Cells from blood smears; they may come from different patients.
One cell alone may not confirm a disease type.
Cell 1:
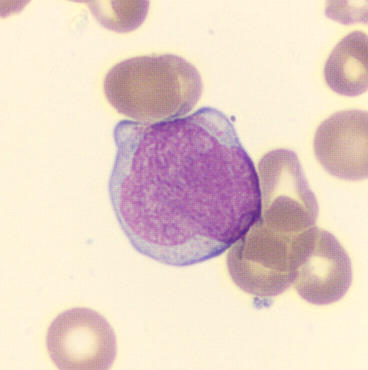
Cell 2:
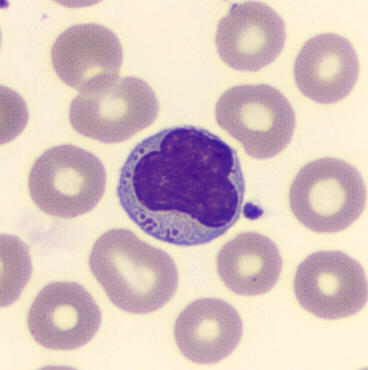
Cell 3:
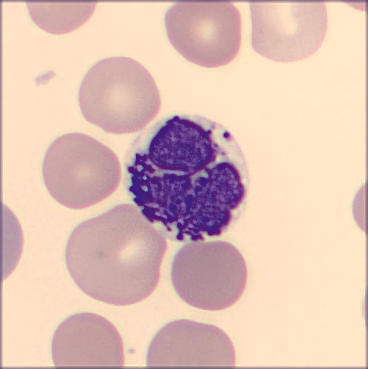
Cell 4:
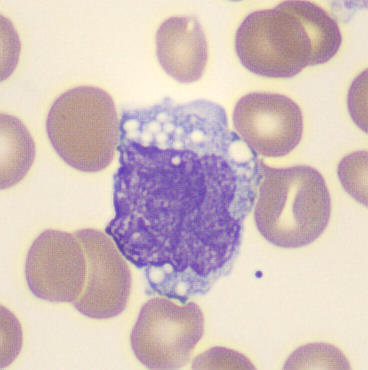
Cell 1: acute promyelocytic leukemia (AML-M3) cell
Cell 2: large granular lymphocyte
Cell 3: basophil
Cell 4: monocyte